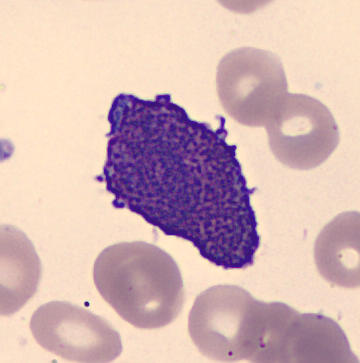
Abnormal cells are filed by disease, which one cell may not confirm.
Blood smear, cell morphology.
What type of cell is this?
Acute promyelocytic leukemia (AML-M3) cell.